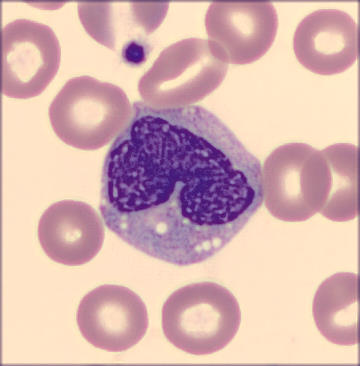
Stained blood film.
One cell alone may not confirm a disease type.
The cell is a monocyte.